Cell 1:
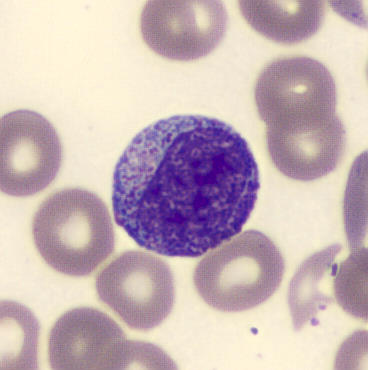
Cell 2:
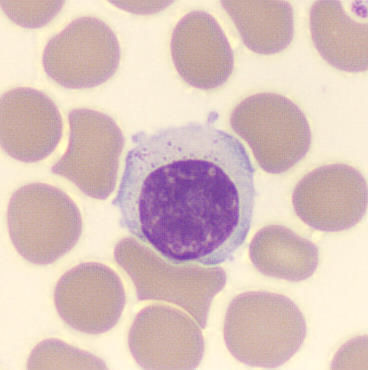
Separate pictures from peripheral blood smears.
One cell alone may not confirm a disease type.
Cell 1: promyelocyte
Cell 2: large granular lymphocyte